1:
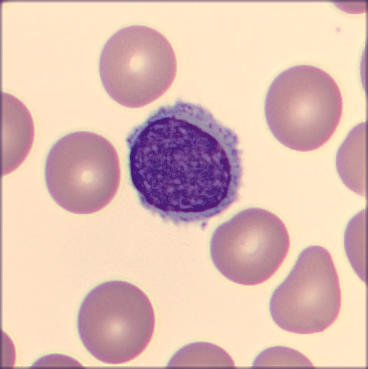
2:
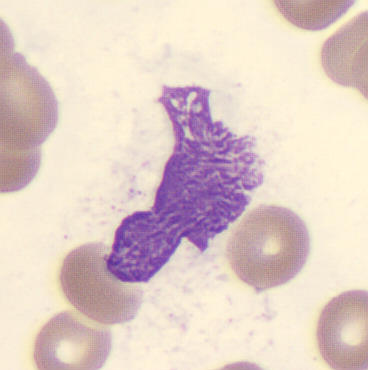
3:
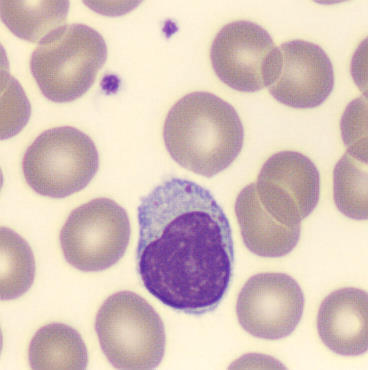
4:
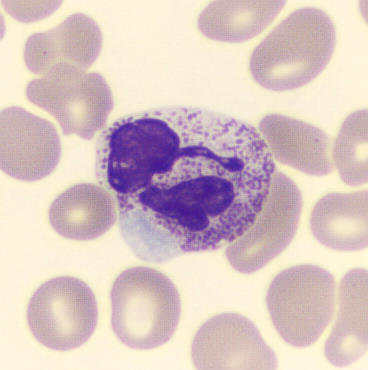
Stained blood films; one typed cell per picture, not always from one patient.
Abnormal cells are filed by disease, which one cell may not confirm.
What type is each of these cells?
1: lymphocyte
2: lysed cell
3: large granular lymphocyte
4: neutrophil